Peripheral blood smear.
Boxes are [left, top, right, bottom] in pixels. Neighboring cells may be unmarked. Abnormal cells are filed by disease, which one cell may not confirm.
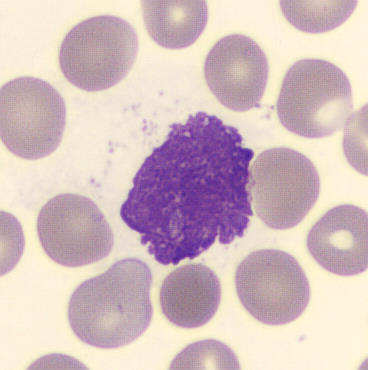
Lysed cell: [121, 111, 258, 267]